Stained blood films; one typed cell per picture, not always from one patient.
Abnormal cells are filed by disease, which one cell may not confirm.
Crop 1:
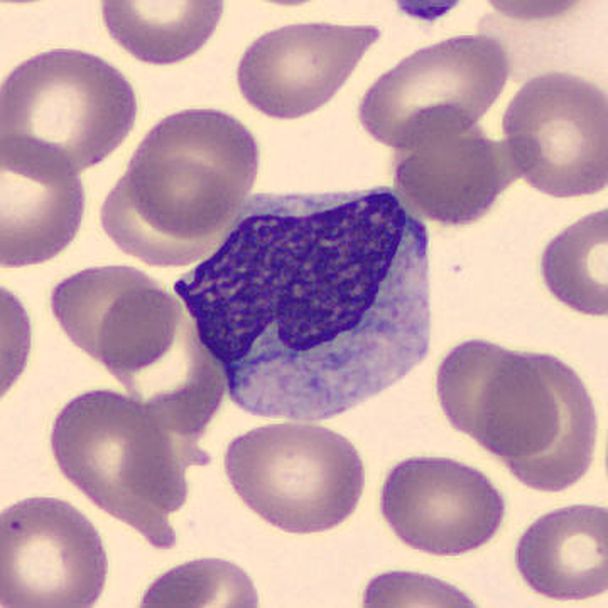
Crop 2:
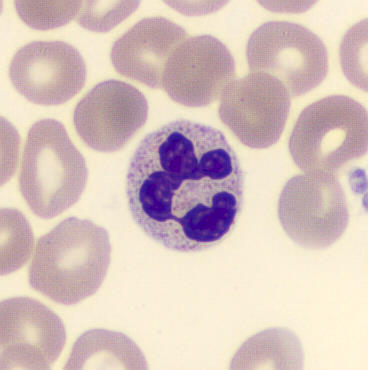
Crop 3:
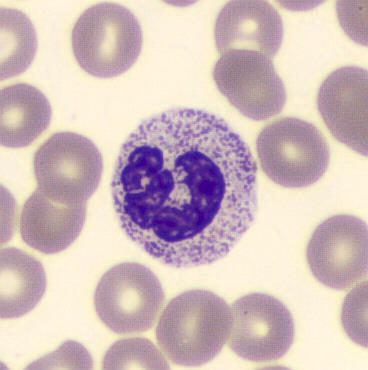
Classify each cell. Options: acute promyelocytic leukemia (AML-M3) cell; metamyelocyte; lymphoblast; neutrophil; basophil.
Crop 1: metamyelocyte
Crop 2: neutrophil
Crop 3: neutrophil